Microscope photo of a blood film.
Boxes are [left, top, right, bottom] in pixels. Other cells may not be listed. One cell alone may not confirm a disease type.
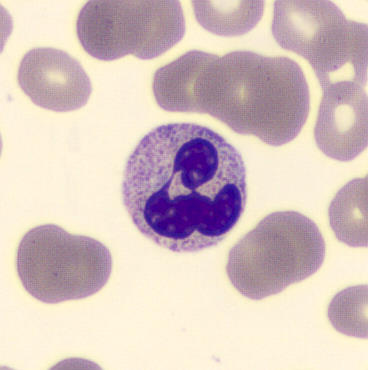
Neutrophil: [120, 120, 249, 256]